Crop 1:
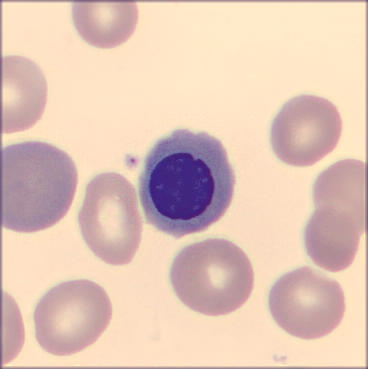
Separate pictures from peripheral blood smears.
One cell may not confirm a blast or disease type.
Erythroblast.
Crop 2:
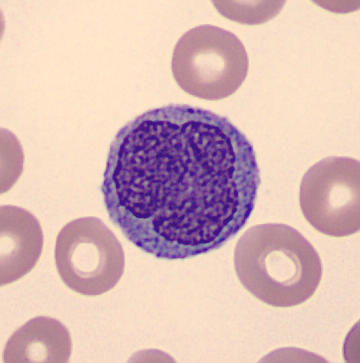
Monoblast.
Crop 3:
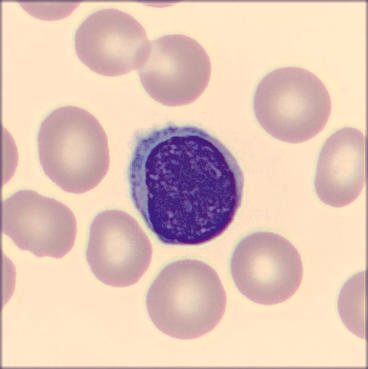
Chronic lymphocytic leukemia cell.